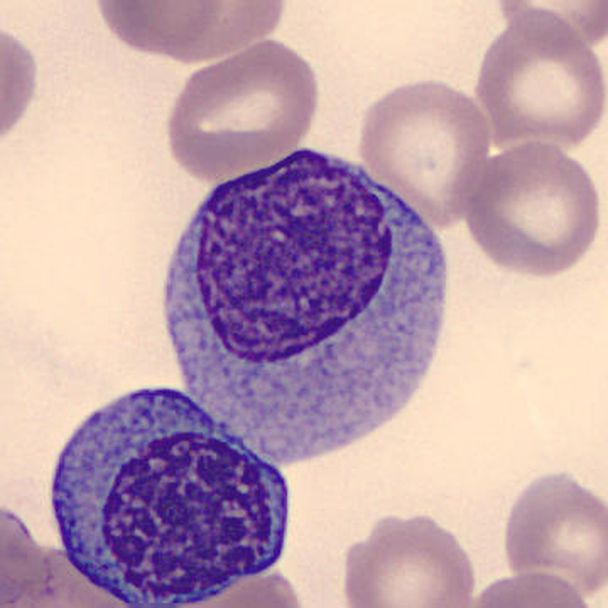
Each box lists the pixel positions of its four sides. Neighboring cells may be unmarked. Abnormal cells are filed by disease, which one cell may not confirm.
Blood smear, cell morphology.
Monoblast: left=162, top=145, right=448, bottom=469